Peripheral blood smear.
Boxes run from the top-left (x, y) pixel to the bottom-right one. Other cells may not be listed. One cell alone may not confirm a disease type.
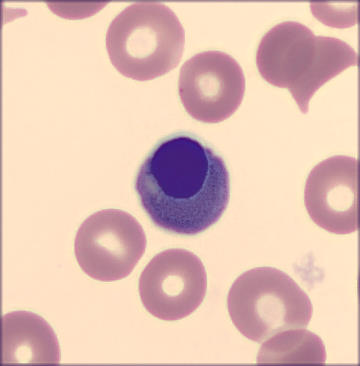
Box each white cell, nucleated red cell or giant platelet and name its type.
Erythroblast: (134, 132) to (230, 235)